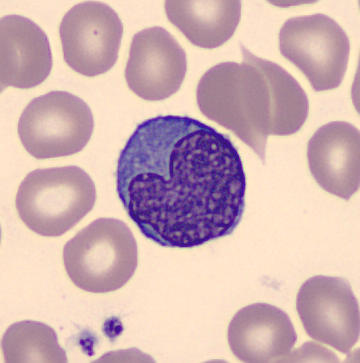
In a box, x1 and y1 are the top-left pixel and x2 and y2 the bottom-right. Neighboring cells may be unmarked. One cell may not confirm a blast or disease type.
Microscope photo of a blood film.
x1=113 y1=114 x2=249 y2=251: hyperbasophilic/activated lymphocyte